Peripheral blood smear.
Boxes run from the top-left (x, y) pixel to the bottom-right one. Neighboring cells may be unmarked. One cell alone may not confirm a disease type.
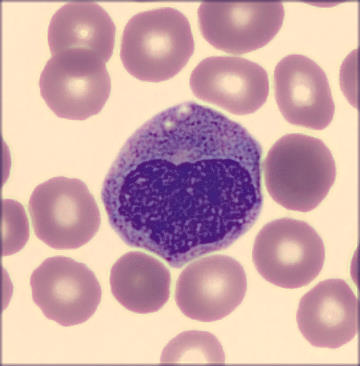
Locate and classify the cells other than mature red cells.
Myelocyte: (100, 101) to (265, 268)